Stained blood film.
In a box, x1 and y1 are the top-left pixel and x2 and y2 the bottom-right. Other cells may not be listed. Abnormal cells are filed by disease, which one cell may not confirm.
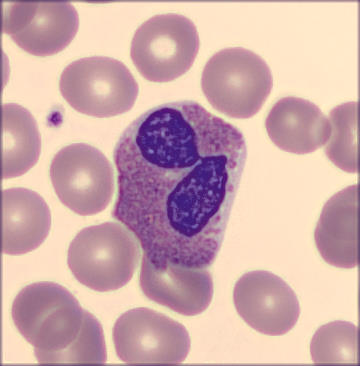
Eosinophil: x1=109 y1=99 x2=248 y2=271